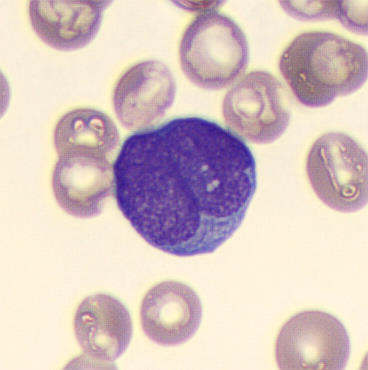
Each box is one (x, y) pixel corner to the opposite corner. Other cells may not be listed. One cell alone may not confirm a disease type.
Peripheral blood smear.
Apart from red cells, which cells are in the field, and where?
Acute promyelocytic leukemia (AML-M3) cell: (110, 113) to (262, 262)